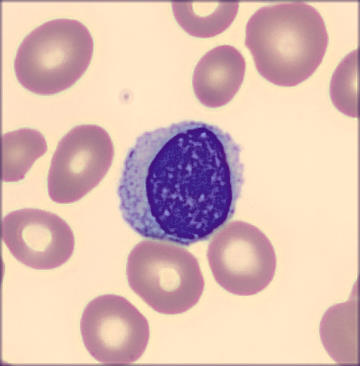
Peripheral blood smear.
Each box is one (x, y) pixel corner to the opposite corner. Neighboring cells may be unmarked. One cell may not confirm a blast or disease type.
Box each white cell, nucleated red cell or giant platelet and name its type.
Lymphocyte: (117, 117) to (244, 247)